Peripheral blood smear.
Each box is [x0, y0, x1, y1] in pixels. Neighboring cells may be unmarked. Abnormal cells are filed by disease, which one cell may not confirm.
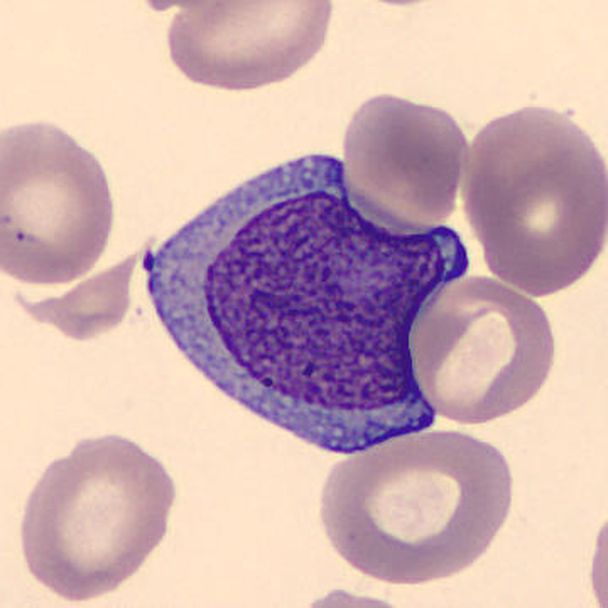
Myeloblast: [142, 150, 471, 459]